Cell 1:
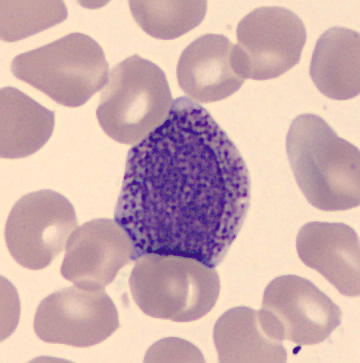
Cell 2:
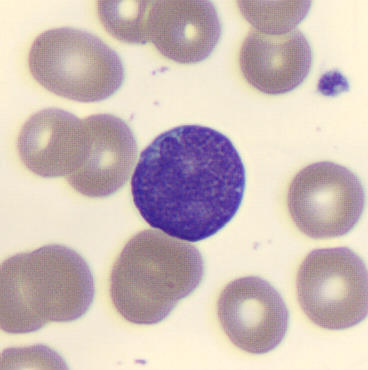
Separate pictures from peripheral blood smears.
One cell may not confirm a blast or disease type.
Cell 1: promyelocyte
Cell 2: myeloblast